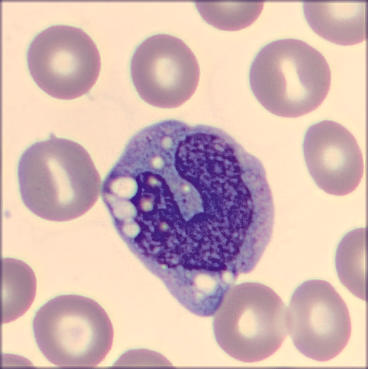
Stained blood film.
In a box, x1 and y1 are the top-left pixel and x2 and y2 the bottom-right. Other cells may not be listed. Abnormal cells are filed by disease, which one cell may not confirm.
Monocyte: x1=100 y1=117 x2=275 y2=317